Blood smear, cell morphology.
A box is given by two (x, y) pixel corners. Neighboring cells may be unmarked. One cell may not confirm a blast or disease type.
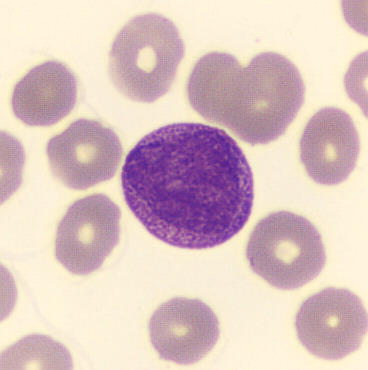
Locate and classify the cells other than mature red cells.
Acute promyelocytic leukemia (AML-M3) cell: (120, 119)-(258, 252)